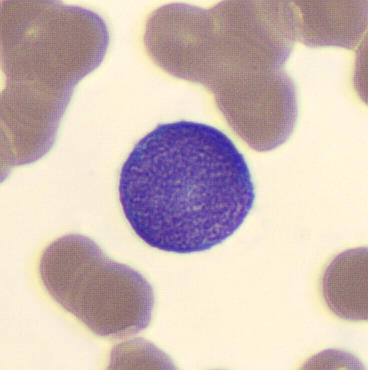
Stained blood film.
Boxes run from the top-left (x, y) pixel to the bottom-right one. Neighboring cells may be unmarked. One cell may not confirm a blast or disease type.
Undifferentiated blast: (114, 116) to (261, 260)